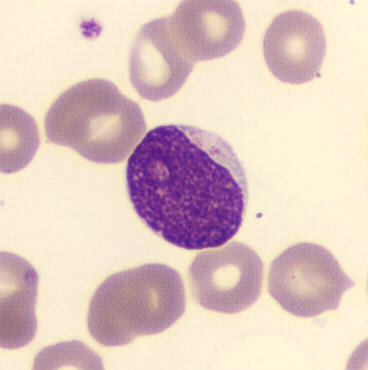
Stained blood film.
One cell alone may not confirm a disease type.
This is a myeloblast.